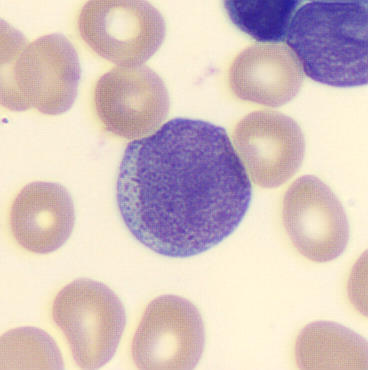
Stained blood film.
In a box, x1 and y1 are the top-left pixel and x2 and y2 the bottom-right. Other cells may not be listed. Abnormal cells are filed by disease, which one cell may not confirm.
Myeloblast: x1=110 y1=115 x2=255 y2=262
Lysed cell: x1=275 y1=0 x2=365 y2=80